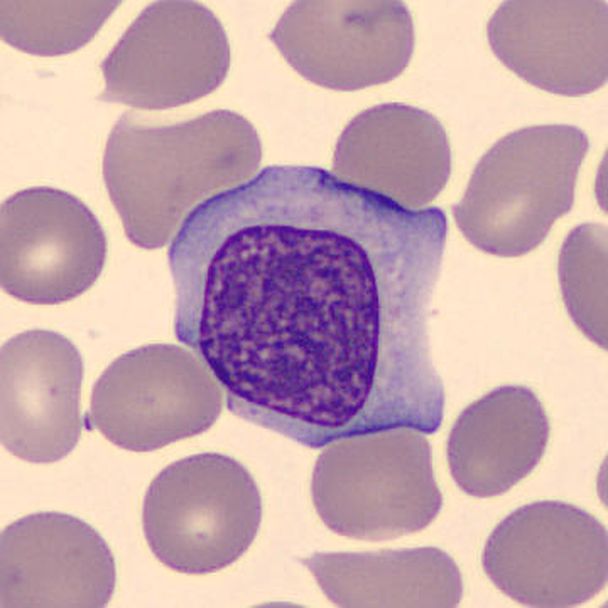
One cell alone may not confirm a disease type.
Microscope photo of a blood film.
Classified as a hyperbasophilic/activated lymphocyte.